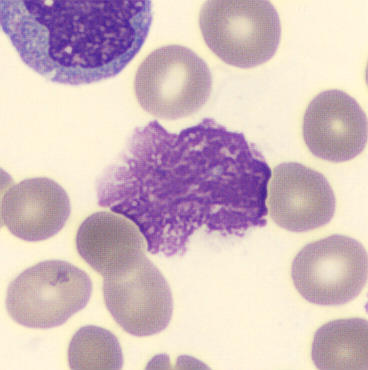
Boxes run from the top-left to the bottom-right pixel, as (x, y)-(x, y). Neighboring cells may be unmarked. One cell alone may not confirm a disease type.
Stained blood film.
Lysed cell: (95, 115)-(274, 259)